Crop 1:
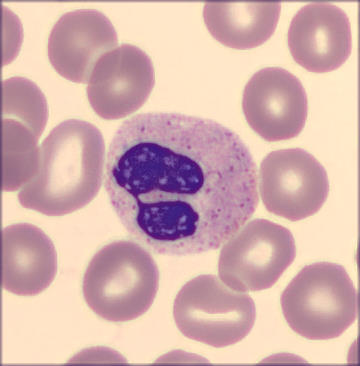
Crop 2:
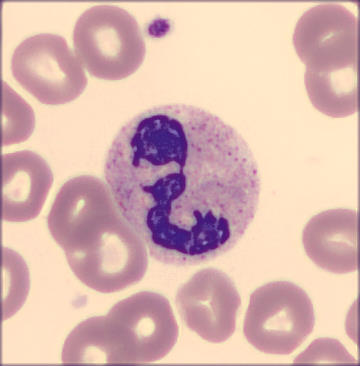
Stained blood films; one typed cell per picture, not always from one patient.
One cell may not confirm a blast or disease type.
Crop 1: neutrophil
Crop 2: neutrophil